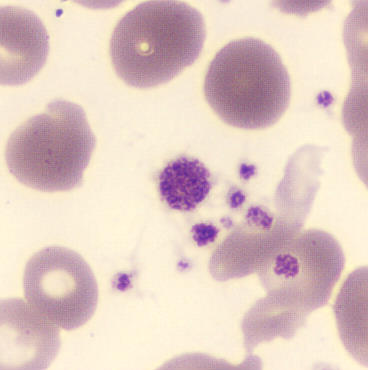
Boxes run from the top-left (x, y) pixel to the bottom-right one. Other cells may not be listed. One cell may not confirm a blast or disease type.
Microscope photo of a blood film.
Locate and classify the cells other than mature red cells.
Giant platelet: (151, 137) to (214, 219)